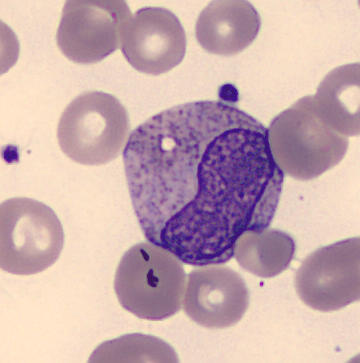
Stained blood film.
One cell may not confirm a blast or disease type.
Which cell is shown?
Metamyelocyte.